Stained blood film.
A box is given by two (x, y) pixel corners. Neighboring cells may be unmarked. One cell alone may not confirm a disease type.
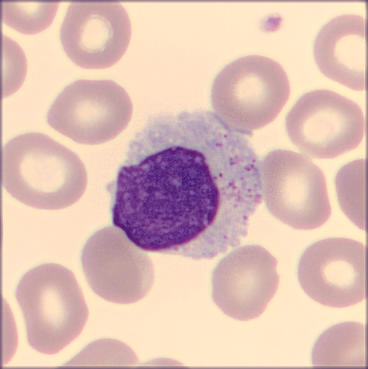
Large granular lymphocyte: (108, 110)-(261, 261)